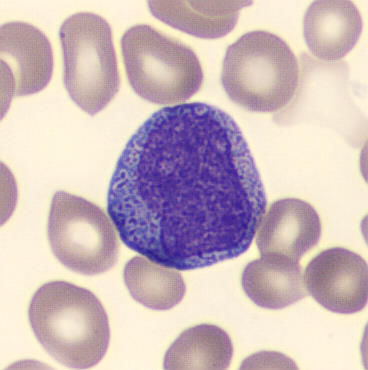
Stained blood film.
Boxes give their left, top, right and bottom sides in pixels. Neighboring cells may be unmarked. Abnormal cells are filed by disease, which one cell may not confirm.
left=103, top=100, right=269, bottom=273: promyelocyte